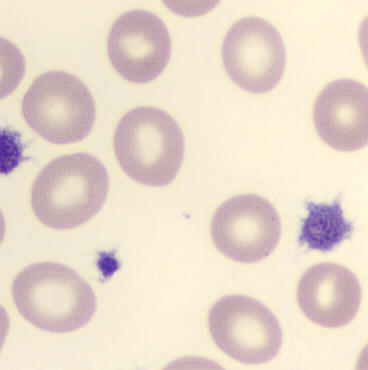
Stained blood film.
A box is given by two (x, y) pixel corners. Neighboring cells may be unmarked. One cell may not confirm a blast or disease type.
Giant platelet: (294, 178)-(362, 272)